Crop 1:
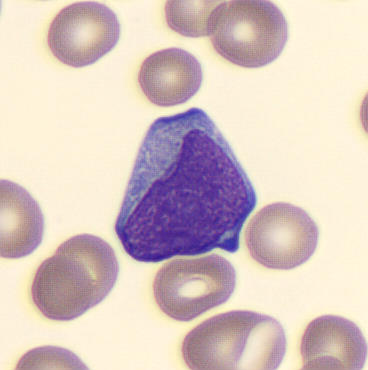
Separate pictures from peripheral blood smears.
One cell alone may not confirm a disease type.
Myeloblast.
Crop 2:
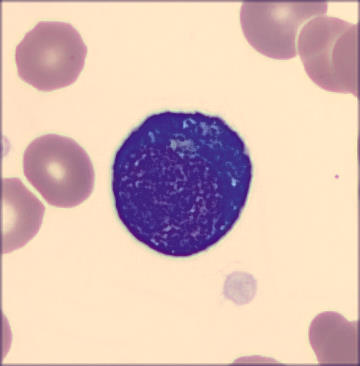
Hyperbasophilic/activated lymphocyte.